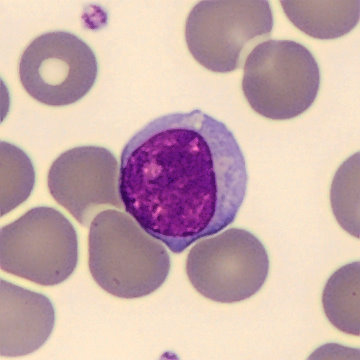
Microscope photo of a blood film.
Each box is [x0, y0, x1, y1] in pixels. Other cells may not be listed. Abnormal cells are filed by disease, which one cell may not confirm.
Hyperbasophilic/activated lymphocyte: [117, 106, 251, 254]